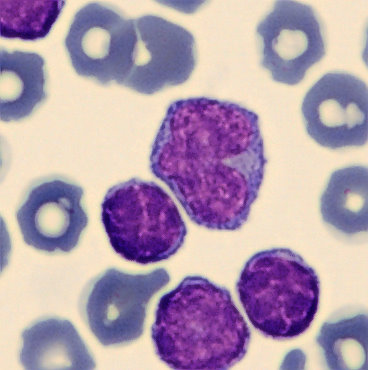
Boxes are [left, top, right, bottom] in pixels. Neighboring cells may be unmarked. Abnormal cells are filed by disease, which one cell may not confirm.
Stained blood film.
6 cells are marked: chronic lymphocytic leukemia cell (6).
[0, 0, 71, 43]: chronic lymphocytic leukemia cell
[97, 175, 187, 266]: chronic lymphocytic leukemia cell
[132, 0, 226, 15]: chronic lymphocytic leukemia cell
[148, 94, 270, 230]: chronic lymphocytic leukemia cell
[149, 271, 249, 370]: chronic lymphocytic leukemia cell
[232, 234, 322, 338]: chronic lymphocytic leukemia cell